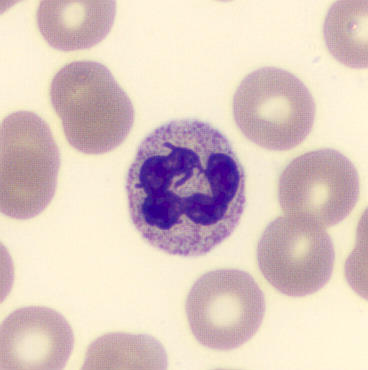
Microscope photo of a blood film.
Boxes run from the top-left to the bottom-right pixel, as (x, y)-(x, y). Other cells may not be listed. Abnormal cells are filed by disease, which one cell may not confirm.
(124, 116)-(250, 261): neutrophil